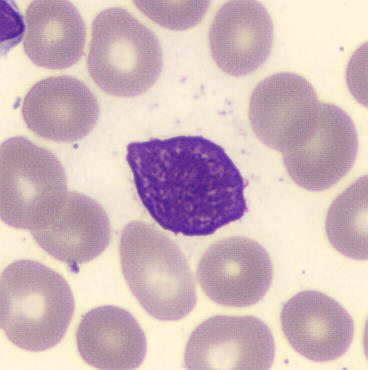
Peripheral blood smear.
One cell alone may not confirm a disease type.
The cell is a lysed cell.